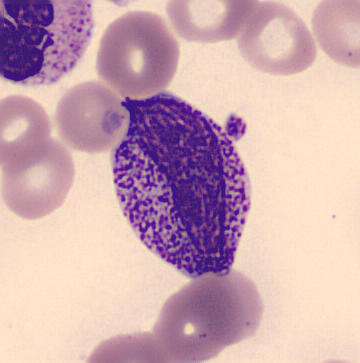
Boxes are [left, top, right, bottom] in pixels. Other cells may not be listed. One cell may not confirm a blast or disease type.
Peripheral blood smear.
[108, 91, 252, 278]: myelocyte